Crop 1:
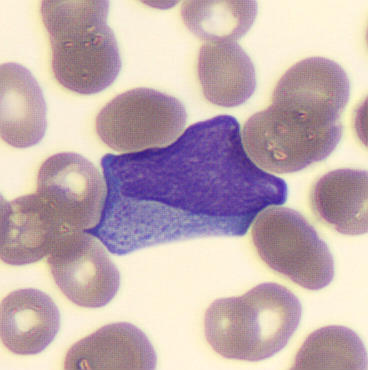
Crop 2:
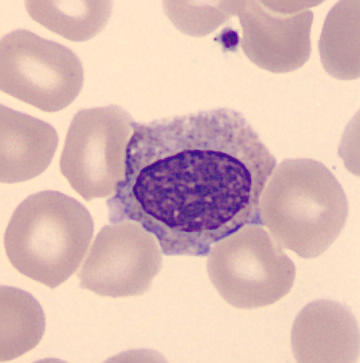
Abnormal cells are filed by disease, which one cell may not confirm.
Cells from blood smears; they may come from different patients.
Crop 1: myeloblast
Crop 2: myelocyte